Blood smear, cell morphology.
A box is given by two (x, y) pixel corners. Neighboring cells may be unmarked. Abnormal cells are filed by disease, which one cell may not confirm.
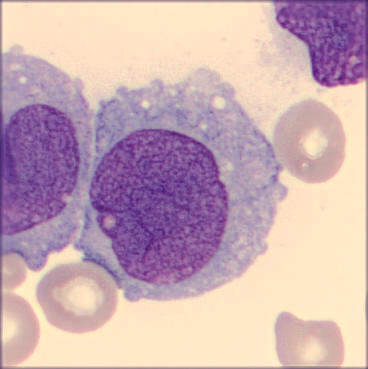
(0, 48)-(86, 258): monoblast
(71, 68)-(286, 303): monoblast